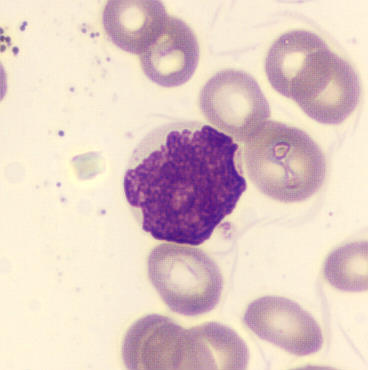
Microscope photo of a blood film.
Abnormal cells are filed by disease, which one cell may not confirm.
This is a lymphoblast.